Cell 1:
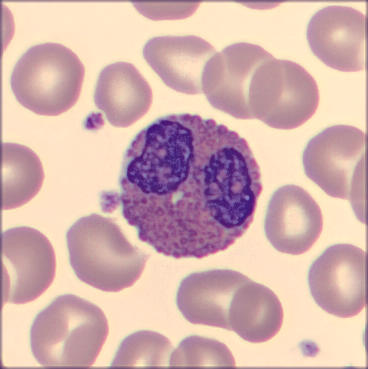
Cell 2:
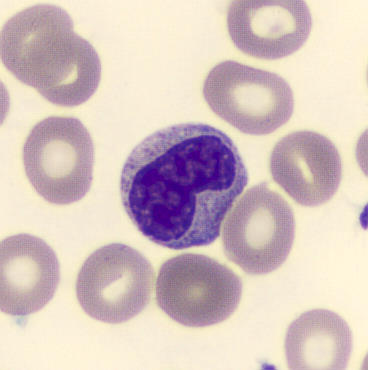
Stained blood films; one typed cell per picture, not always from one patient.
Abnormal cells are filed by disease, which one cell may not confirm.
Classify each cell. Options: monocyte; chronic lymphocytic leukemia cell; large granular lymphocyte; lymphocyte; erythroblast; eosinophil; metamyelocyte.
Cell 1: eosinophil
Cell 2: metamyelocyte